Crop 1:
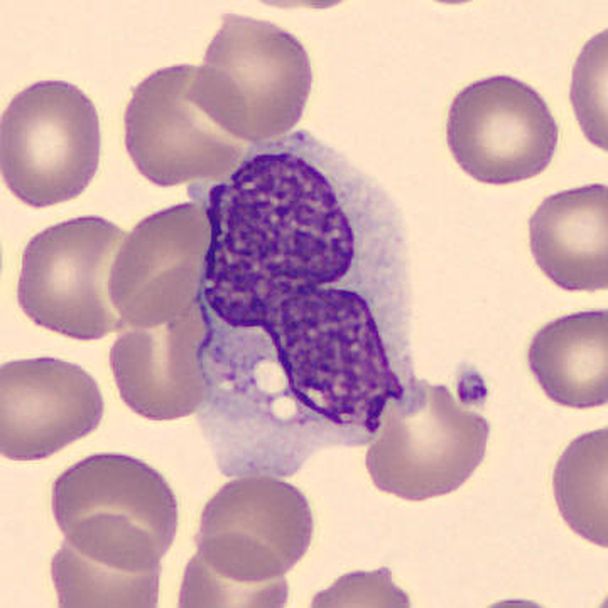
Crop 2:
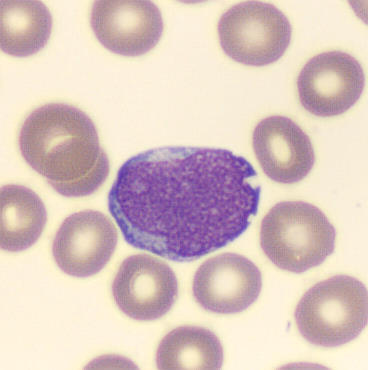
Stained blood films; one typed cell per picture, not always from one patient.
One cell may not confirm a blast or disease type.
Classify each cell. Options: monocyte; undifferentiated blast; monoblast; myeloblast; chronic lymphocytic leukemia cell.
Crop 1: monocyte
Crop 2: undifferentiated blast